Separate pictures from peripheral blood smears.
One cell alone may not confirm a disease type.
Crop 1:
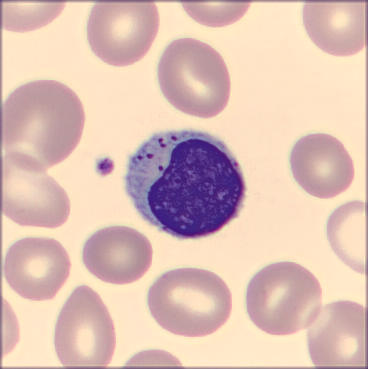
Large granular lymphocyte.
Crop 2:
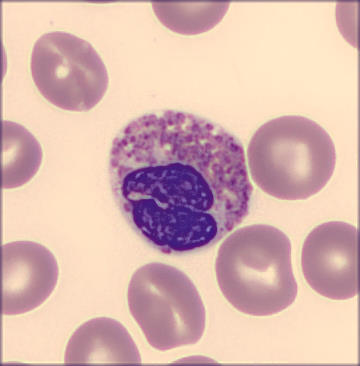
Eosinophil.
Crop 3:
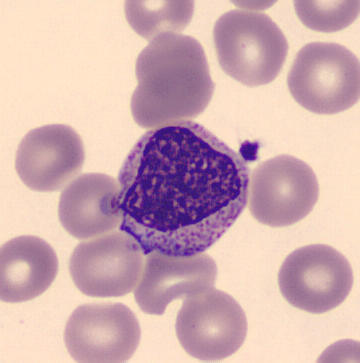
Myelocyte.
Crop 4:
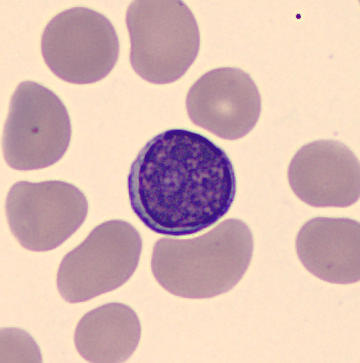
Chronic lymphocytic leukemia cell.
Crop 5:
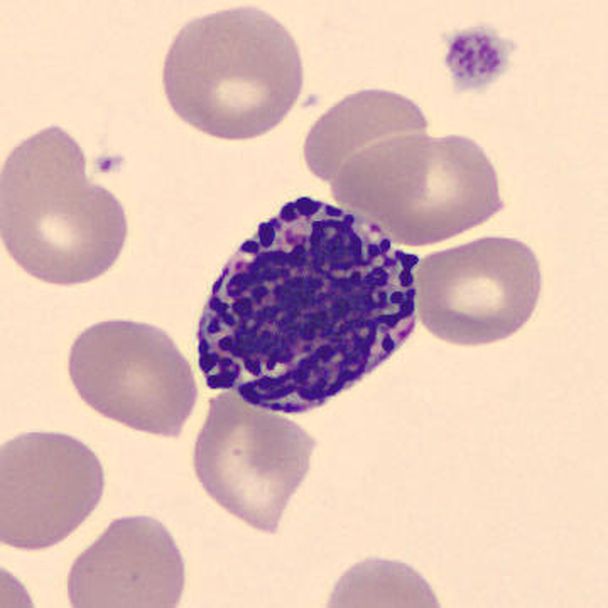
Basophil.
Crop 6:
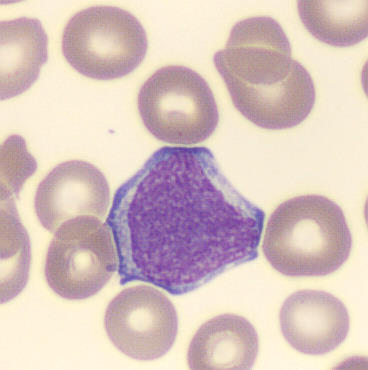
Undifferentiated blast.
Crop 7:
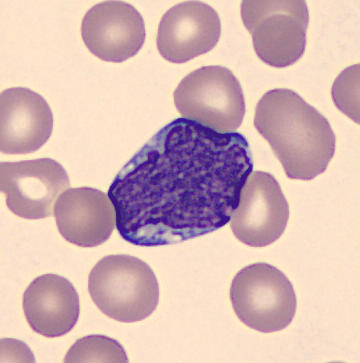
Lymphoblast.
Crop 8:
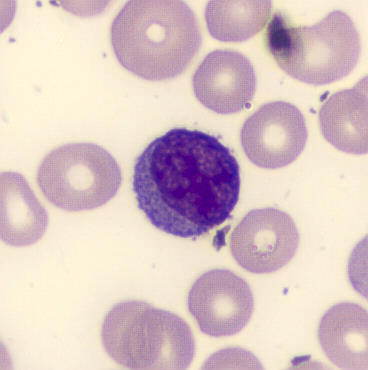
Lymphoblast.